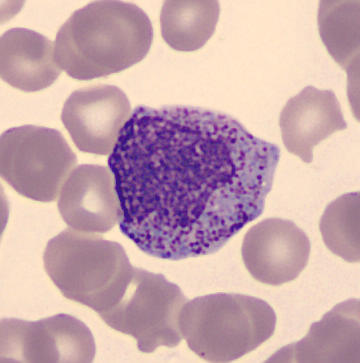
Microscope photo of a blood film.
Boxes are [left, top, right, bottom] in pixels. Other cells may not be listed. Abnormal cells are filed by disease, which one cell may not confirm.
[110, 100, 280, 262]: myelocyte